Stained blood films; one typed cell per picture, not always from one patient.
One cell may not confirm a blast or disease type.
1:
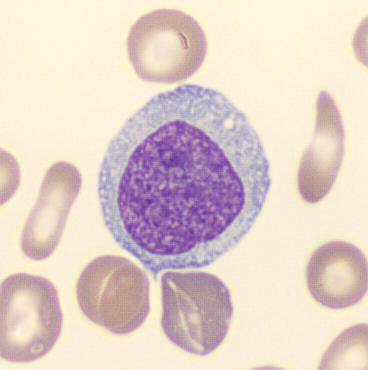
Hyperbasophilic/activated lymphocyte.
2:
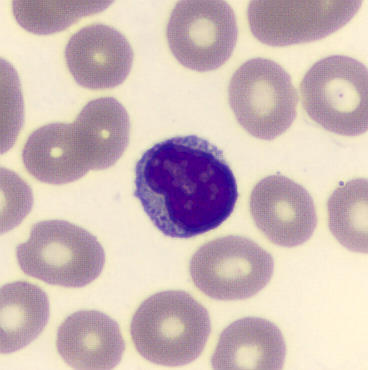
Lymphocyte.
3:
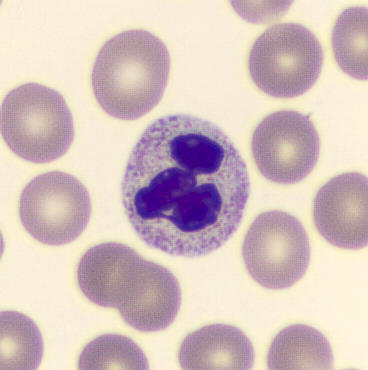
Neutrophil.
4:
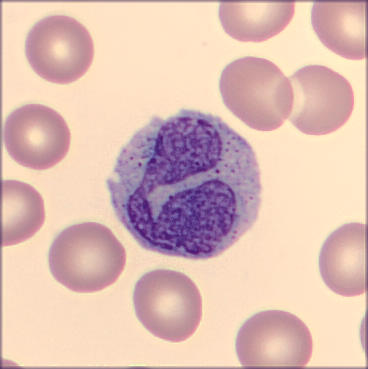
Monocyte.